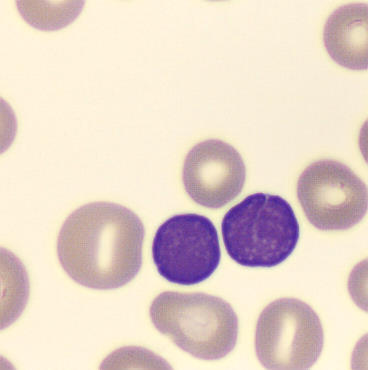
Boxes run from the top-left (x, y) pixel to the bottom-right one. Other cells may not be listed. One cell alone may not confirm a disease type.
Blood smear, cell morphology.
(149, 210) to (222, 287): follicular lymphoma cell
(220, 190) to (301, 270): follicular lymphoma cell